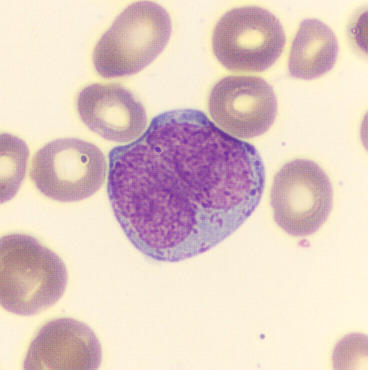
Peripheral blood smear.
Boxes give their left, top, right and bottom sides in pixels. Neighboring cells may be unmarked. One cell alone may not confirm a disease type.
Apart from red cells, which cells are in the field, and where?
Acute promyelocytic leukemia (AML-M3) cell: left=104, top=106, right=267, bottom=264